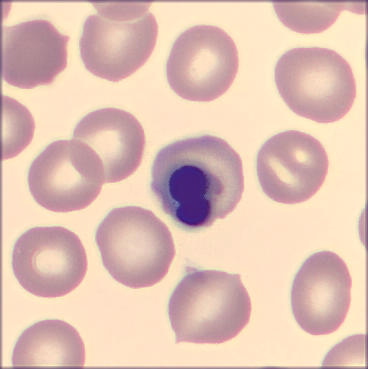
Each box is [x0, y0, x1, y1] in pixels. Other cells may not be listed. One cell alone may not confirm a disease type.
Microscope photo of a blood film.
Erythroblast: [150, 133, 244, 230]